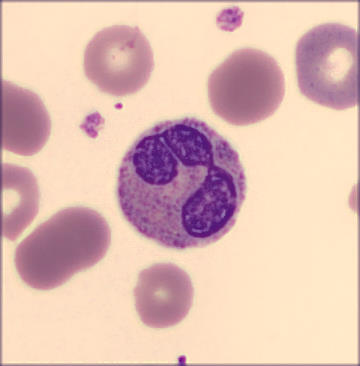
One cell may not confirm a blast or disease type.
Microscope photo of a blood film.
Cell type: eosinophil.